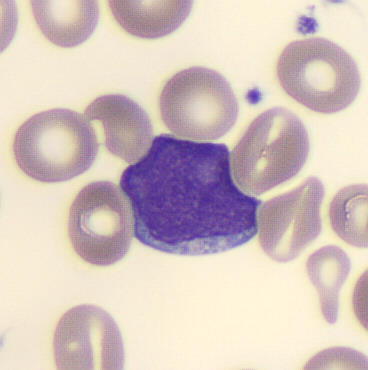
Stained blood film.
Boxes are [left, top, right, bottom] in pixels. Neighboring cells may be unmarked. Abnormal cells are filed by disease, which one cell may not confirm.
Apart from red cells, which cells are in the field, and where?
Undifferentiated blast: [116, 132, 263, 259]